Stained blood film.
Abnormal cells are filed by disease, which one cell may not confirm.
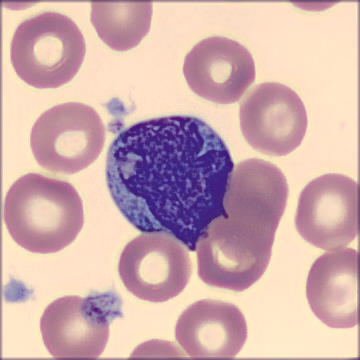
Cell type: myeloblast.